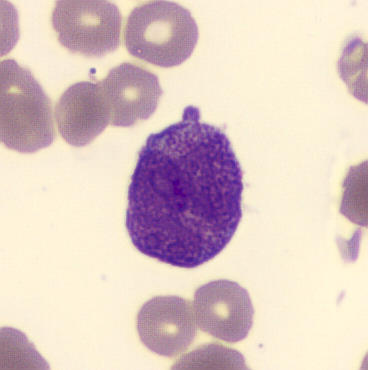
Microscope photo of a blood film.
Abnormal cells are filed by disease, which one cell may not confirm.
The cell is an acute promyelocytic leukemia (AML-M3) cell.